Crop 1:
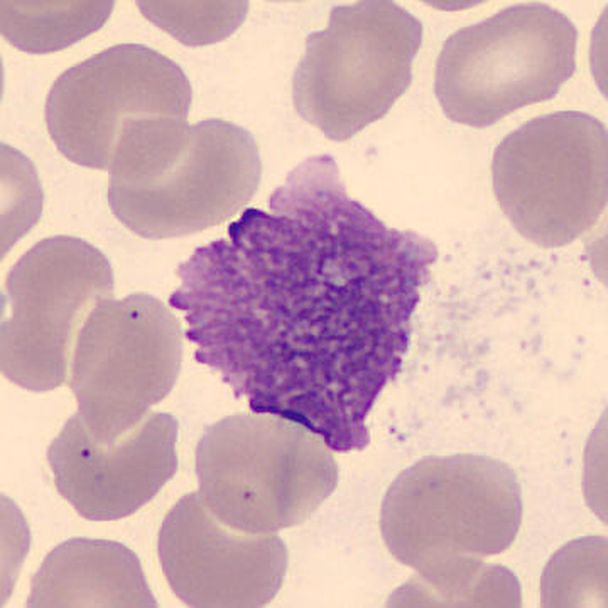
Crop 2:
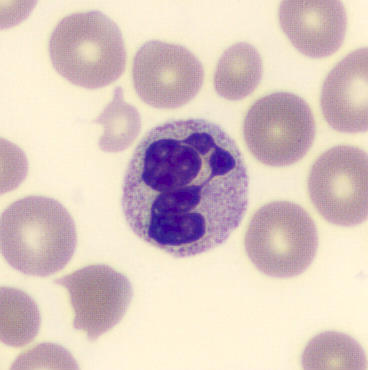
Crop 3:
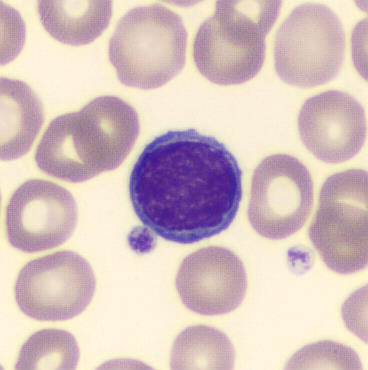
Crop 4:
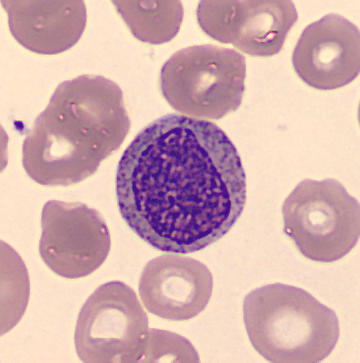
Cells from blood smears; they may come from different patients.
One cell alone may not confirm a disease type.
Crop 1: lysed cell
Crop 2: neutrophil
Crop 3: marginal zone lymphoma cell
Crop 4: myelocyte